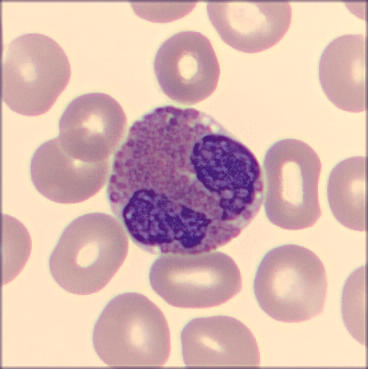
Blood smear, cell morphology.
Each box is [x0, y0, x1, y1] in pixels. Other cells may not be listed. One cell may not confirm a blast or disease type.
Eosinophil: [105, 103, 263, 257]